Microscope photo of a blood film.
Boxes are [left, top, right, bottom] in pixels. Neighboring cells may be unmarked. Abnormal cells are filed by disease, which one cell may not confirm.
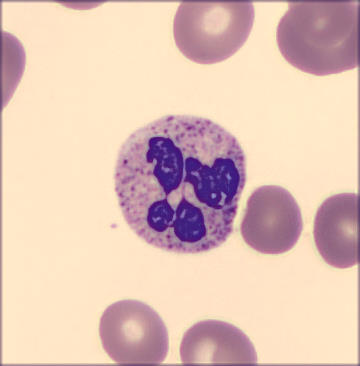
Neutrophil: [110, 113, 247, 257]